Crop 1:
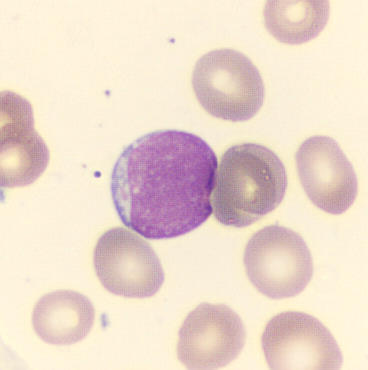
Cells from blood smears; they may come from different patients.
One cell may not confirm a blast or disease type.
Lymphoblast.
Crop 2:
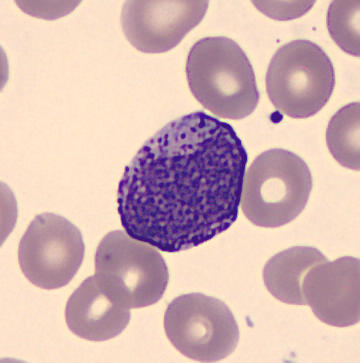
Myelocyte.
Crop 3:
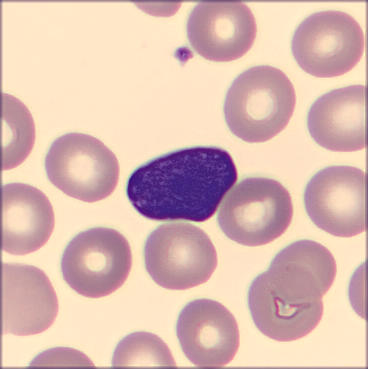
Follicular lymphoma cell.